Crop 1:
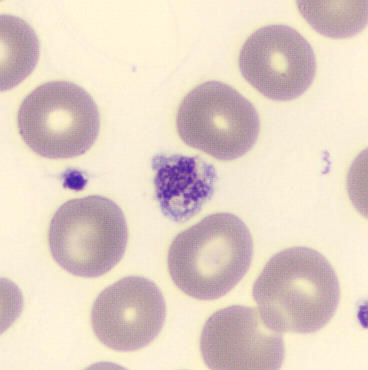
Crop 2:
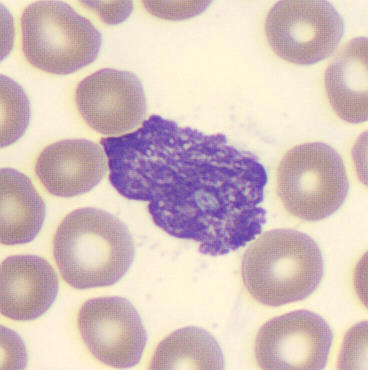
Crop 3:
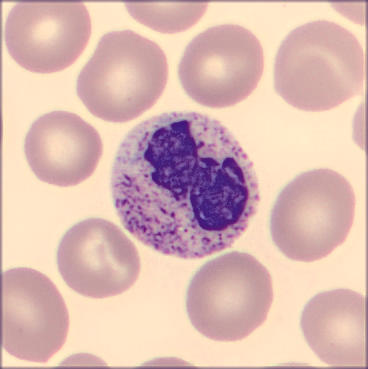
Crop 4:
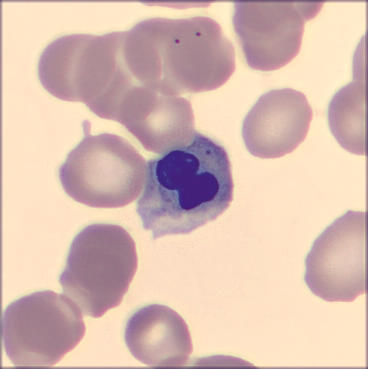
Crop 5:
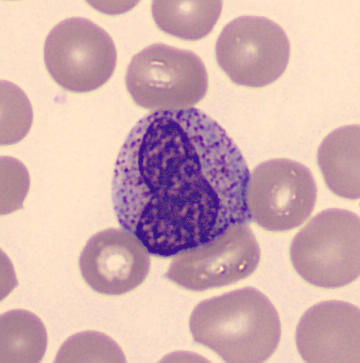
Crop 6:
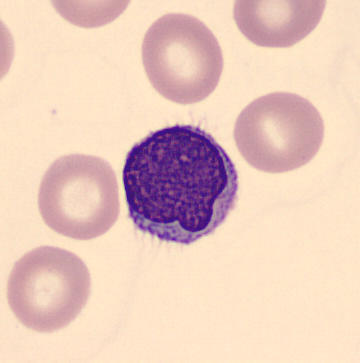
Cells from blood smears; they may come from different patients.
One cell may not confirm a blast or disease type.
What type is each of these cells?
Crop 1: giant platelet
Crop 2: lysed cell
Crop 3: neutrophil
Crop 4: erythroblast
Crop 5: metamyelocyte
Crop 6: marginal zone lymphoma cell